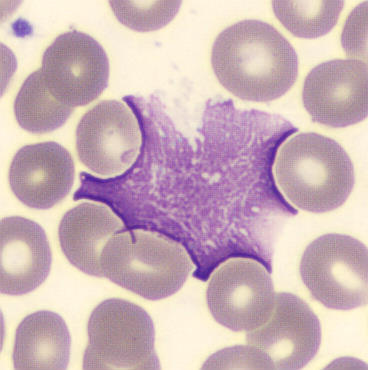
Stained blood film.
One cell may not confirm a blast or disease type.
Lysed cell.